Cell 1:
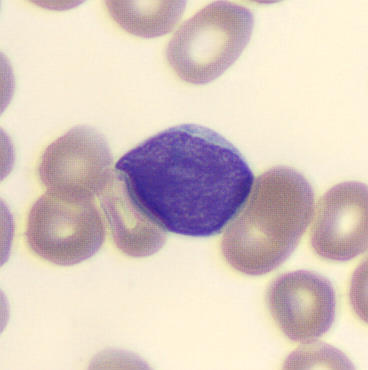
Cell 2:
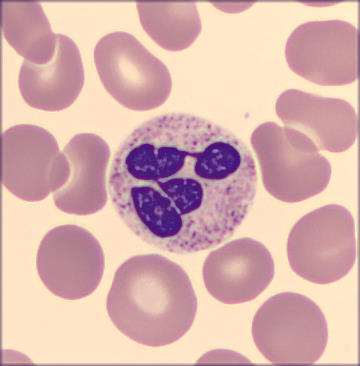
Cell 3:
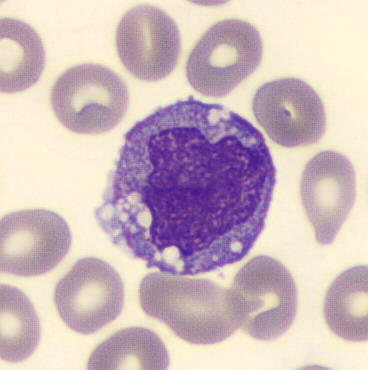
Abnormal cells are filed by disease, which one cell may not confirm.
Stained blood films; one typed cell per picture, not always from one patient.
Cell 1: undifferentiated blast
Cell 2: neutrophil
Cell 3: monocyte